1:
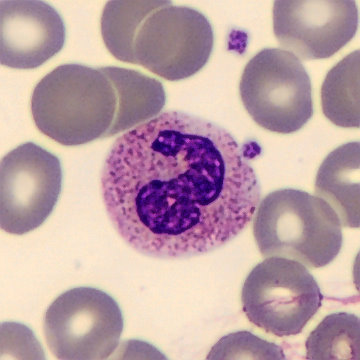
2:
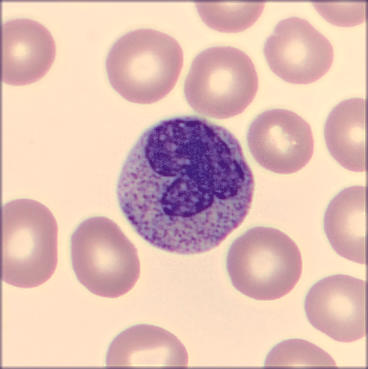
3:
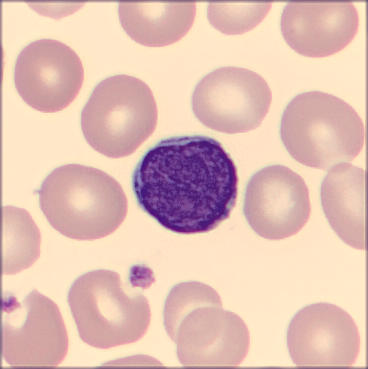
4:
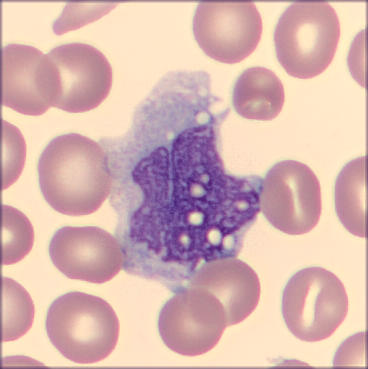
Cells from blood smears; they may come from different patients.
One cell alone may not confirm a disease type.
1: neutrophil
2: neutrophil
3: Sézary cell
4: monocyte